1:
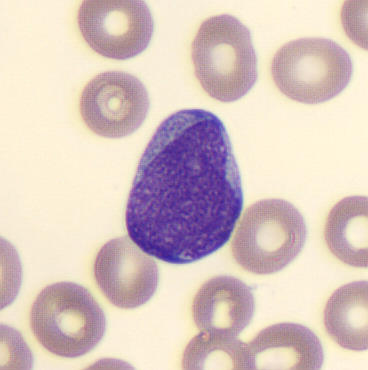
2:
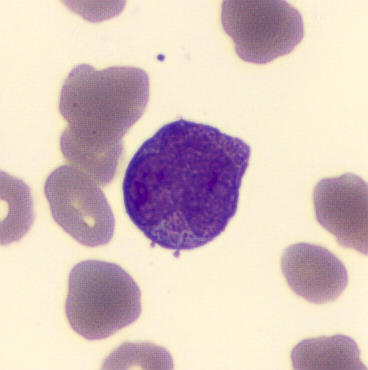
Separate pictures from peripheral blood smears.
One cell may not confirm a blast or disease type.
1: myeloblast
2: acute promyelocytic leukemia (AML-M3) cell